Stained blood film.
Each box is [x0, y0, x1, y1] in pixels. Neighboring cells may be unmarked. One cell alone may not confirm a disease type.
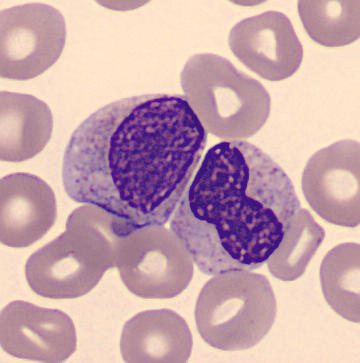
Myelocyte: [63, 59, 186, 229]
Metamyelocyte: [170, 138, 300, 277]